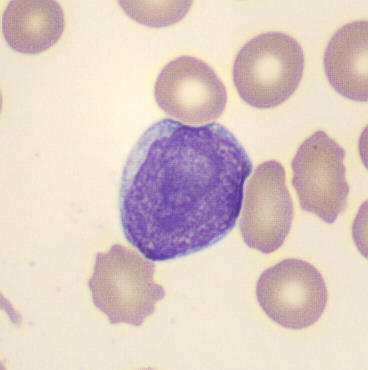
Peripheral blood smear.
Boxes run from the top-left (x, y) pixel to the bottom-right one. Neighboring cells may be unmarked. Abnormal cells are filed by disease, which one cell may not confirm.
(112, 114) to (254, 265): undifferentiated blast